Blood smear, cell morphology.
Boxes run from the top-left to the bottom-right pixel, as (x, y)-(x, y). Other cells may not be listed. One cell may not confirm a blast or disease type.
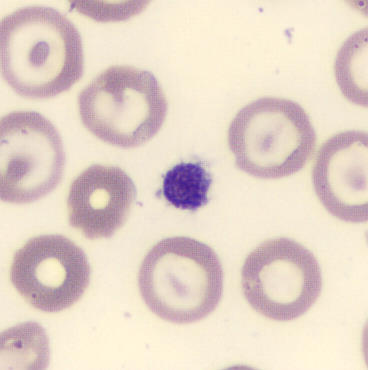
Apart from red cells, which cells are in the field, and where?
Giant platelet: (157, 160)-(213, 212)